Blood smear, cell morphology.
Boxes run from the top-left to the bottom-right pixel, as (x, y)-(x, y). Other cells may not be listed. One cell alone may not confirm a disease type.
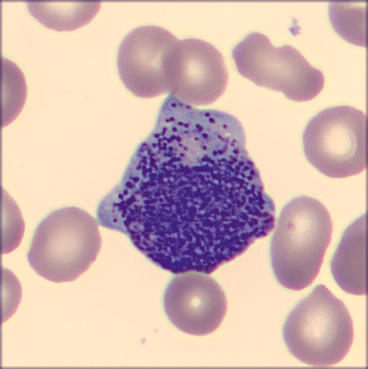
(94, 98)-(276, 276): promyelocyte